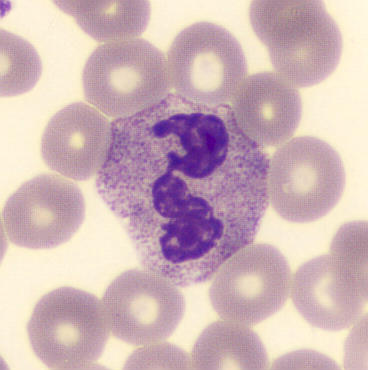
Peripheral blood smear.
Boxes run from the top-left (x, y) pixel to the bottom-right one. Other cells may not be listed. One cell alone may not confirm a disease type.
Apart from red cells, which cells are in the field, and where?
Neutrophil: (94, 89) to (268, 290)